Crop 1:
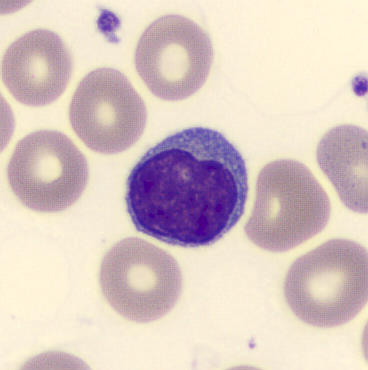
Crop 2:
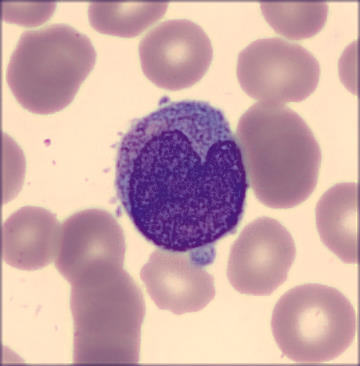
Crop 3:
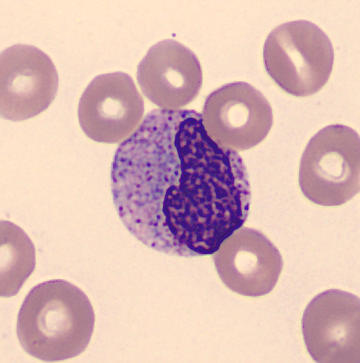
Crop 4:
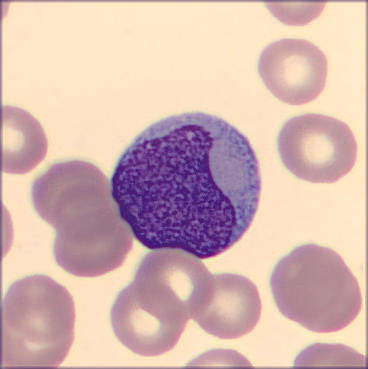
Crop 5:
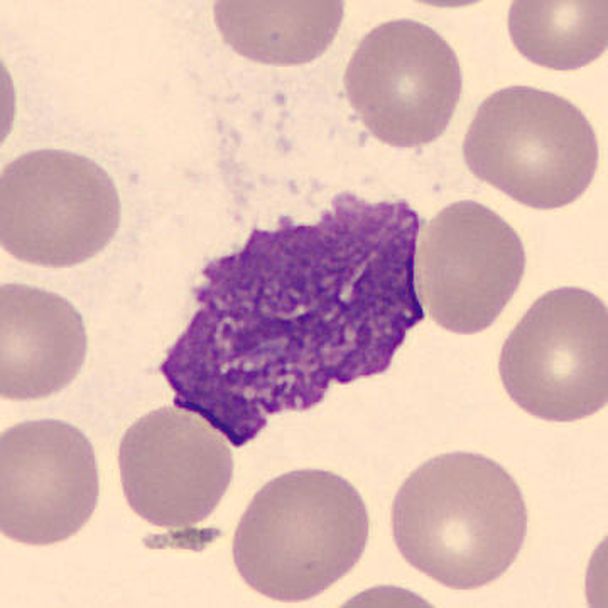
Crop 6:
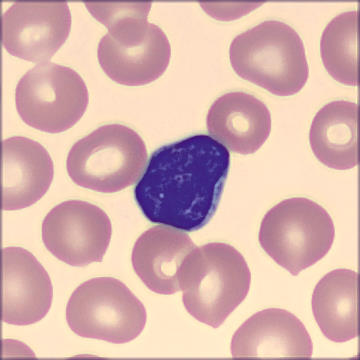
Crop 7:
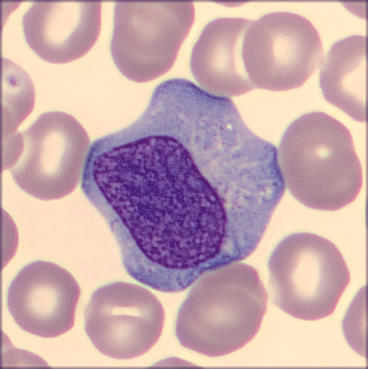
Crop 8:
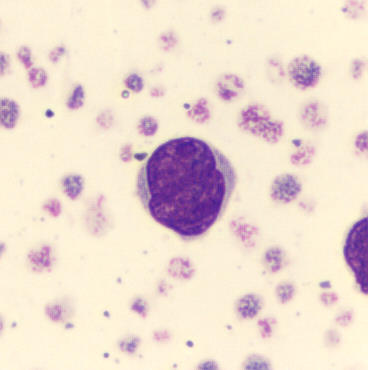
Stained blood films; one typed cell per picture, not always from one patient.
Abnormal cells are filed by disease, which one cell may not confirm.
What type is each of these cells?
Crop 1: lymphocyte
Crop 2: acute promyelocytic leukemia (AML-M3) cell
Crop 3: metamyelocyte
Crop 4: myeloblast
Crop 5: lysed cell
Crop 6: chronic lymphocytic leukemia cell
Crop 7: hyperbasophilic/activated lymphocyte
Crop 8: Sézary cell